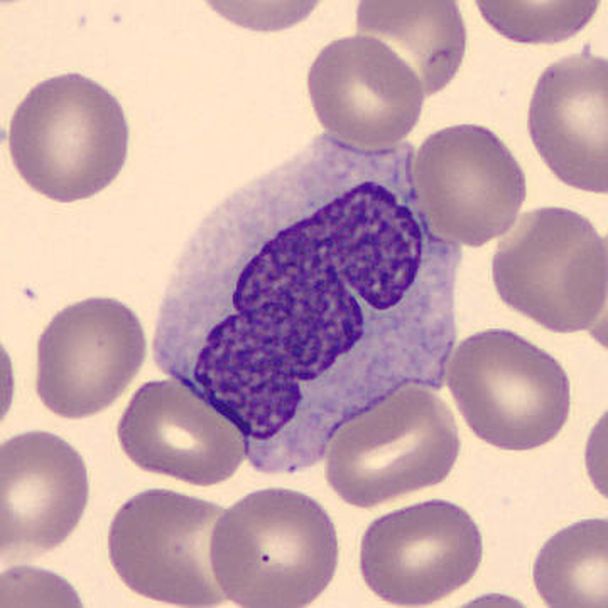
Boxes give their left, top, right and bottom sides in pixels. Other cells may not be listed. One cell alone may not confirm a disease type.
Peripheral blood smear.
Monocyte: left=153, top=129, right=460, bottom=475